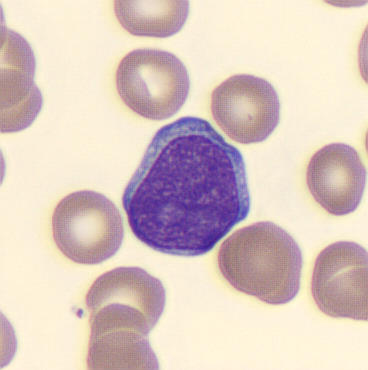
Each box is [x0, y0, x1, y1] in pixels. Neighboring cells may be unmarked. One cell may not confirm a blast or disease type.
Stained blood film.
Lymphoblast: [120, 114, 255, 260]